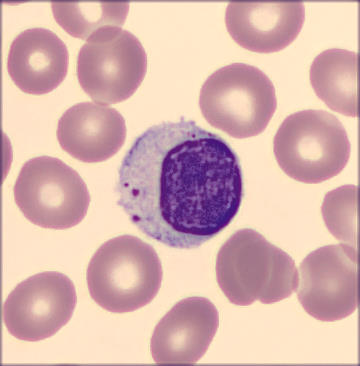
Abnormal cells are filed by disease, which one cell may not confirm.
Peripheral blood smear.
Cell type: large granular lymphocyte.